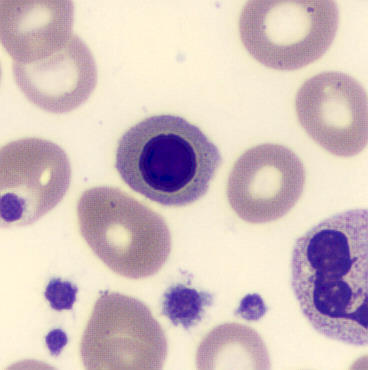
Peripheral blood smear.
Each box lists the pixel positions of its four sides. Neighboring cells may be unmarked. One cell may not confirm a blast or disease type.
Erythroblast: left=96, top=101, right=224, bottom=226
Giant platelet: left=150, top=246, right=256, bottom=344
Neutrophil: left=280, top=200, right=368, bottom=332
3 cells are marked: erythroblast (1), giant platelet (1) and neutrophil (1).